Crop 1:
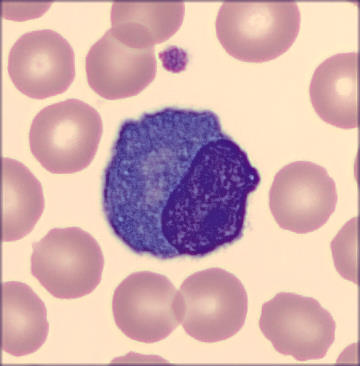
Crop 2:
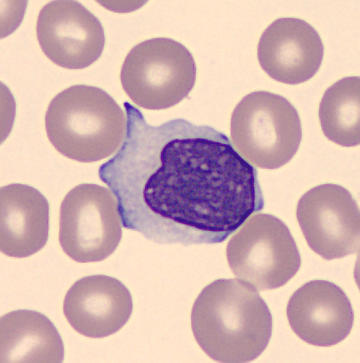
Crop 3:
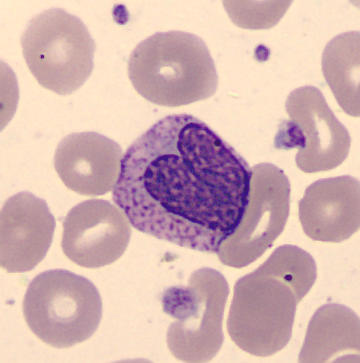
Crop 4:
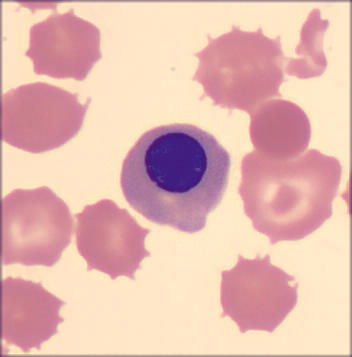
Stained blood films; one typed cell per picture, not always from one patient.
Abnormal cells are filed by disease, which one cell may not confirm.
Crop 1: hyperbasophilic/activated lymphocyte
Crop 2: hyperbasophilic/activated lymphocyte
Crop 3: metamyelocyte
Crop 4: erythroblast